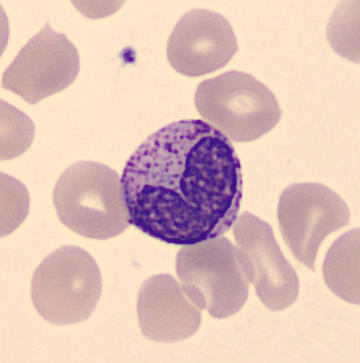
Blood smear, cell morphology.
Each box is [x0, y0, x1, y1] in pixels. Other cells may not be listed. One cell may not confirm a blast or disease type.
[118, 117, 245, 246]: metamyelocyte